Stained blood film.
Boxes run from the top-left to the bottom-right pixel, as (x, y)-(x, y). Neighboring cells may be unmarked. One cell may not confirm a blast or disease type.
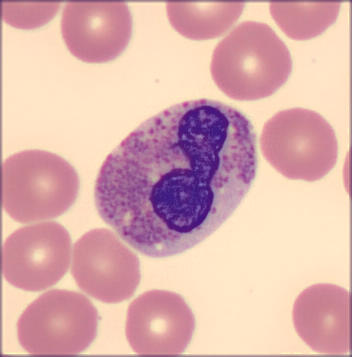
Eosinophil: (92, 97)-(259, 260)